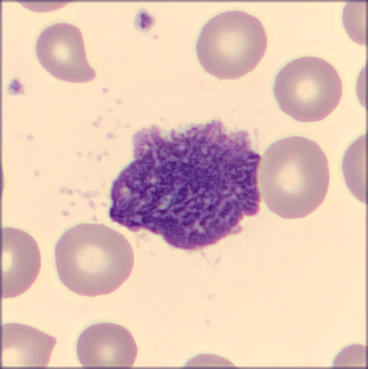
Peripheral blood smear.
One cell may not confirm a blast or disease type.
Lysed cell.